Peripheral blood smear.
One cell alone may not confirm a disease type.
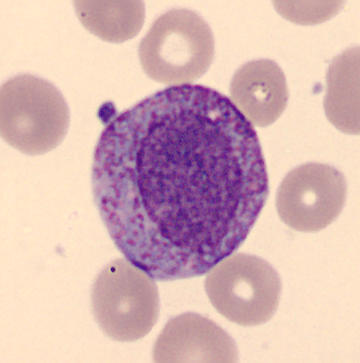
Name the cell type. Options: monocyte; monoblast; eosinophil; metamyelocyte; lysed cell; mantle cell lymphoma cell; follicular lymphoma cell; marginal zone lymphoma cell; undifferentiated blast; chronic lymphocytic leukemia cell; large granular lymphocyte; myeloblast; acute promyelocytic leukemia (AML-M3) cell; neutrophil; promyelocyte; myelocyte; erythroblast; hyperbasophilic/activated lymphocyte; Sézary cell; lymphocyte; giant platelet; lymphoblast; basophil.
Promyelocyte.